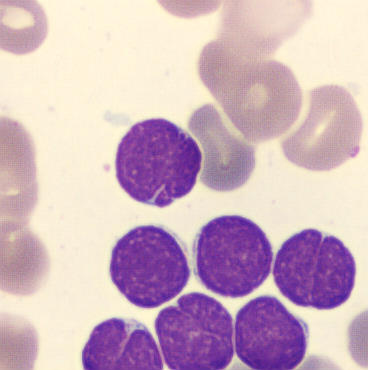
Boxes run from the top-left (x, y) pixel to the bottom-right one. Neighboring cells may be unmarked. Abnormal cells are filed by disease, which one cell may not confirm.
Stained blood film.
4 cells are marked: follicular lymphoma cell (4).
Follicular lymphoma cell: (106, 219) to (190, 309)
Follicular lymphoma cell: (112, 115) to (202, 209)
Follicular lymphoma cell: (191, 212) to (274, 298)
Follicular lymphoma cell: (271, 228) to (357, 309)